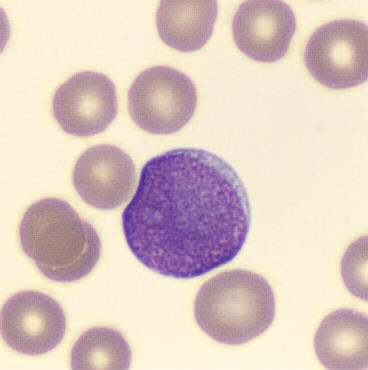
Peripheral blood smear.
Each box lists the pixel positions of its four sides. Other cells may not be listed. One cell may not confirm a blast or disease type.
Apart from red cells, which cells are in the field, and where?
Undifferentiated blast: left=122, top=145, right=254, bottom=280